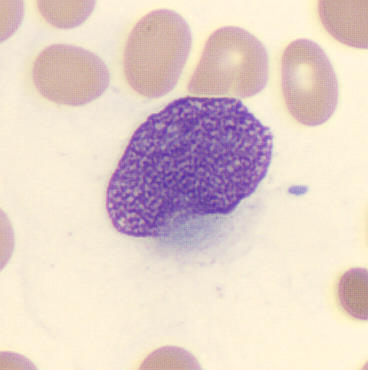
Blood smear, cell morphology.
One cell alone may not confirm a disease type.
Lysed cell.